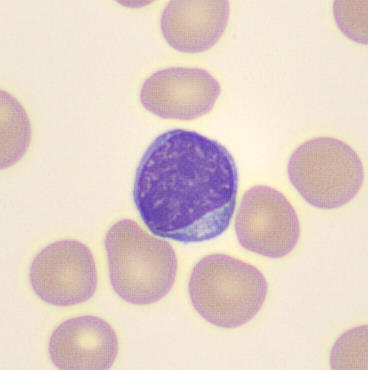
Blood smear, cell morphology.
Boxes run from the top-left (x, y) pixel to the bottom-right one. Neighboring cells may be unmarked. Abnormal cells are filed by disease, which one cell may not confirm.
Lymphocyte: (129, 123) to (243, 246)